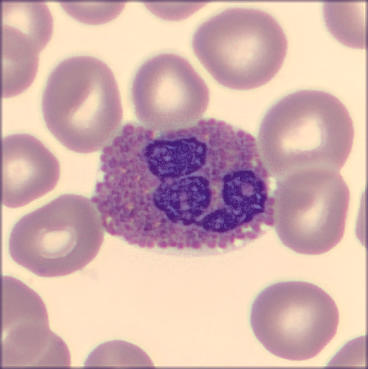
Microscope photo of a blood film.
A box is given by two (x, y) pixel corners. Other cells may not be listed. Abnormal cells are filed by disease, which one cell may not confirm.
Eosinophil: (90, 116)-(272, 259)